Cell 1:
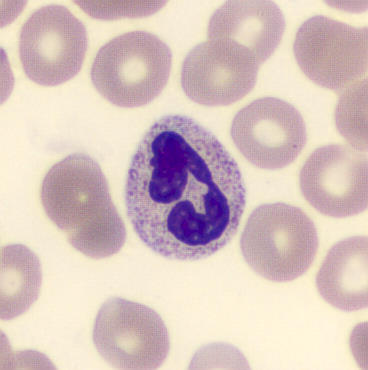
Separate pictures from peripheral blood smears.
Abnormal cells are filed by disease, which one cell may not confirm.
Neutrophil.
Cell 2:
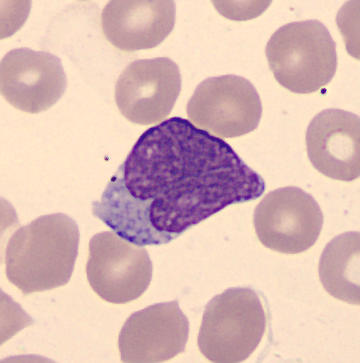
Large granular lymphocyte.
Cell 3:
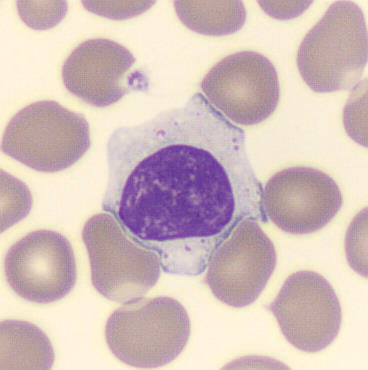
Large granular lymphocyte.
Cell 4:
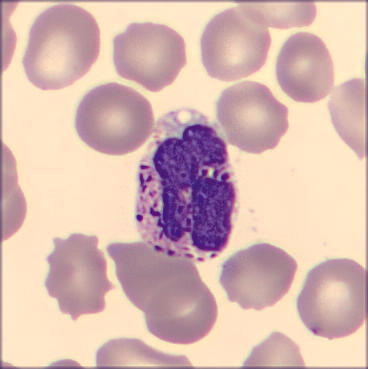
Basophil.